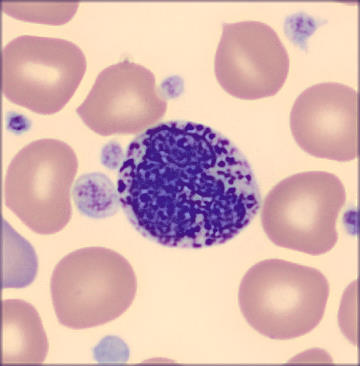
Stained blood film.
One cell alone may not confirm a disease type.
The cell is a basophil.